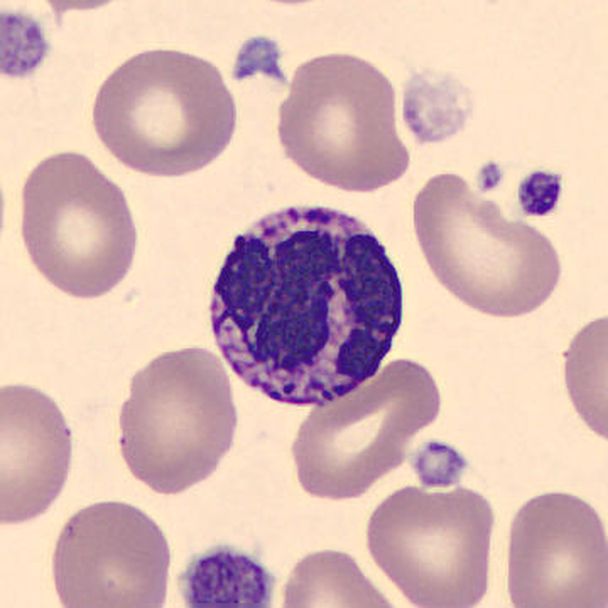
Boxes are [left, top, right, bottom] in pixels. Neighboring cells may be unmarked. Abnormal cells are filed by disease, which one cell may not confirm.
Microscope photo of a blood film.
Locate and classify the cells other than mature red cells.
Basophil: [208, 202, 405, 409]